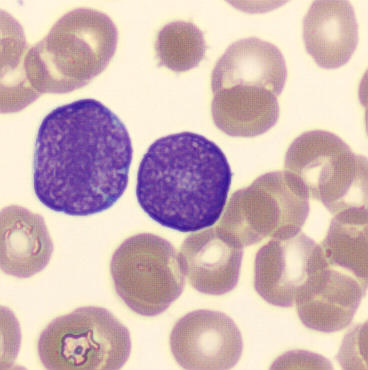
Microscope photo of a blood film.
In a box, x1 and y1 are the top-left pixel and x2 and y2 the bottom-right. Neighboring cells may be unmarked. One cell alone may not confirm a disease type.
Lymphoblast: x1=31 y1=98 x2=133 y2=219
Lymphoblast: x1=133 y1=127 x2=232 y2=232